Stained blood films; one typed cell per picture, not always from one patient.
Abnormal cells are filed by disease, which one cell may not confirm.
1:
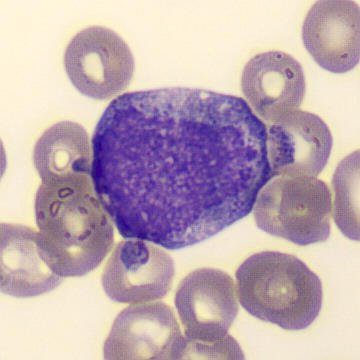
Promyelocyte.
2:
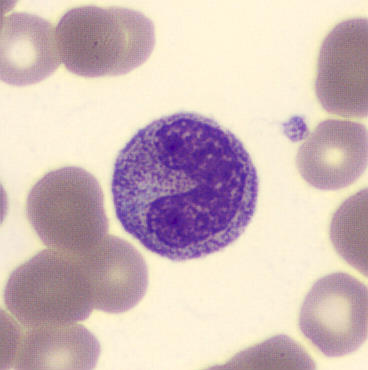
Metamyelocyte.
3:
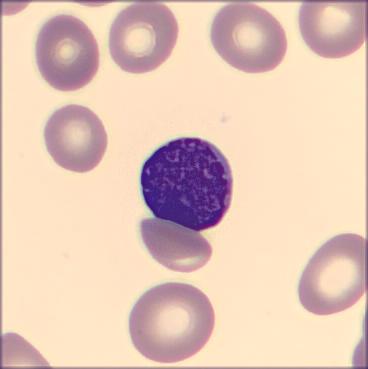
Lymphoblast.